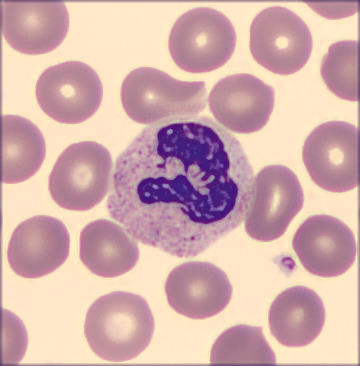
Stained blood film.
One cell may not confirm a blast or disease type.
This is a neutrophil.